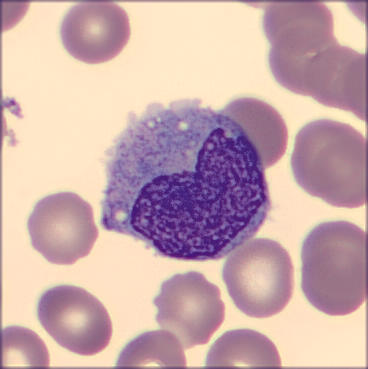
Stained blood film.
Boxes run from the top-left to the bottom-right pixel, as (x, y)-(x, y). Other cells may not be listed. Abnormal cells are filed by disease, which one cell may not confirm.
Monocyte: (97, 98)-(270, 262)